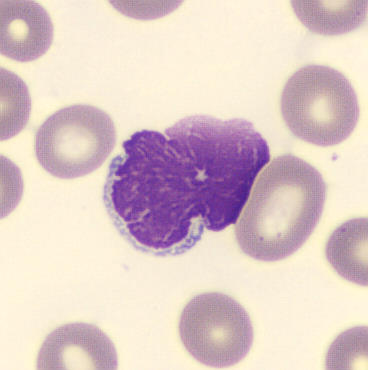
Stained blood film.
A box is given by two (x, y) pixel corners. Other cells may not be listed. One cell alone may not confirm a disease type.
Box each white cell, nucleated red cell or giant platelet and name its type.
Lysed cell: (100, 114)-(270, 260)